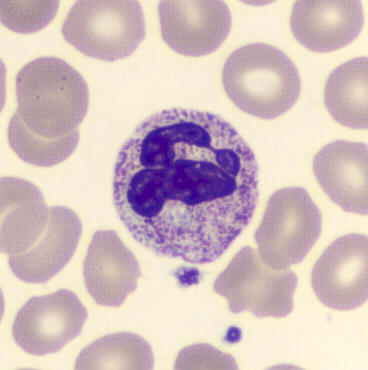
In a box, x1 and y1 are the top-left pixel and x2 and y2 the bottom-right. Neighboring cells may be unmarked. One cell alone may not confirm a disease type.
Microscope photo of a blood film.
x1=111 y1=105 x2=262 y2=265: neutrophil